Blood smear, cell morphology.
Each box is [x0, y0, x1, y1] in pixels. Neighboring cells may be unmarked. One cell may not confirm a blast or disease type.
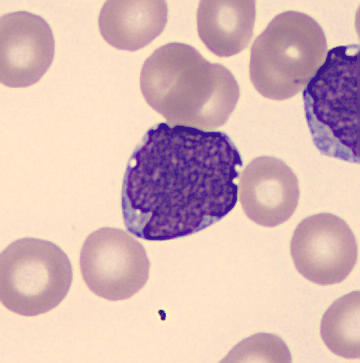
Lymphoblast: [119, 121, 242, 242]